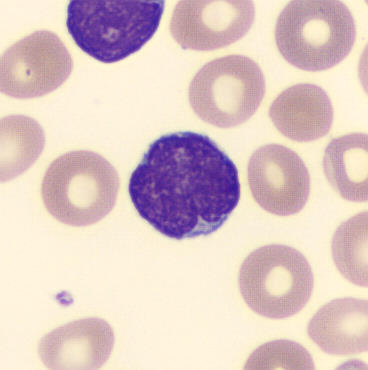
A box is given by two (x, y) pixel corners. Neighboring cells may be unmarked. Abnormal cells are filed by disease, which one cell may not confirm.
Microscope photo of a blood film.
Mantle cell lymphoma cell: (127, 128)-(242, 241)